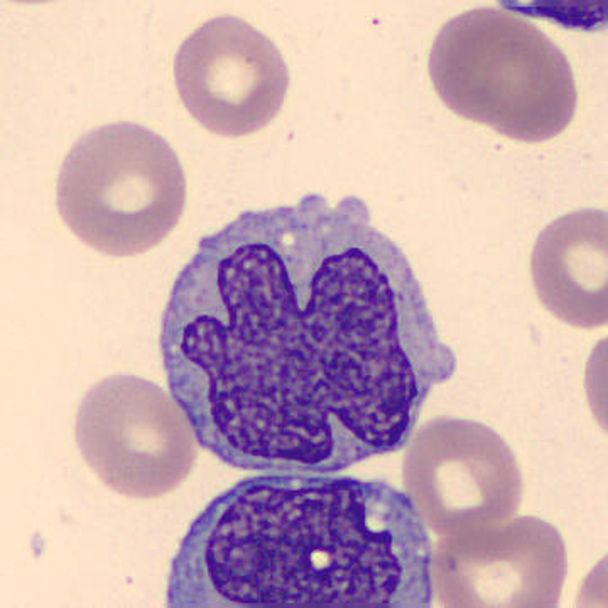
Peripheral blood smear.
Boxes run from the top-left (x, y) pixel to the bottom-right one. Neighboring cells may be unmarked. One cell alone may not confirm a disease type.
Monoblast: (154, 191) to (455, 484)